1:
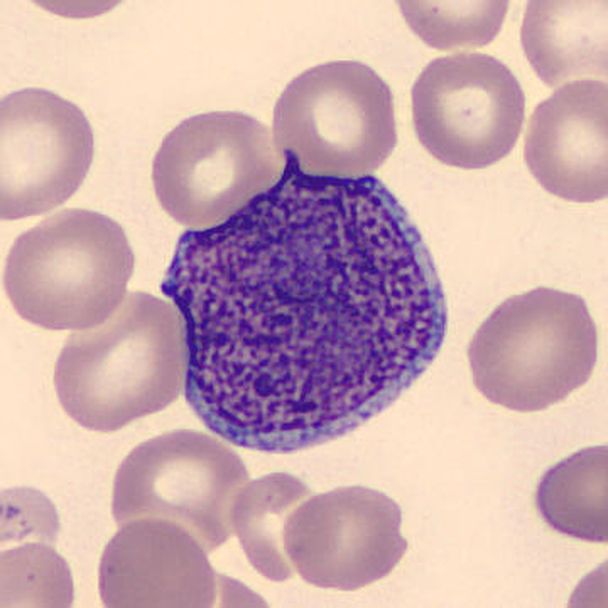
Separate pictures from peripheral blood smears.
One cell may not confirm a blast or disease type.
Myeloblast.
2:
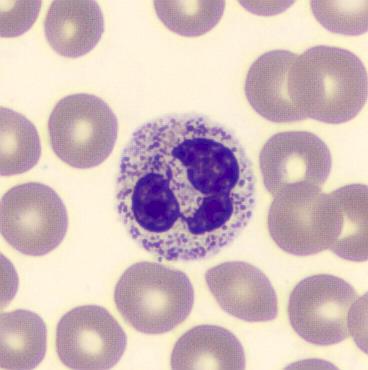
Neutrophil.
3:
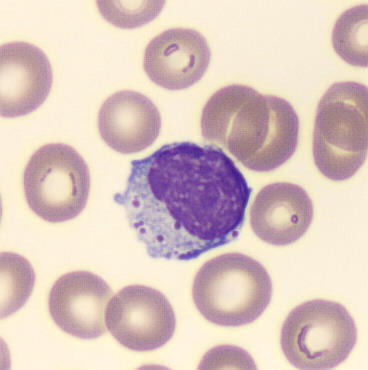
Large granular lymphocyte.
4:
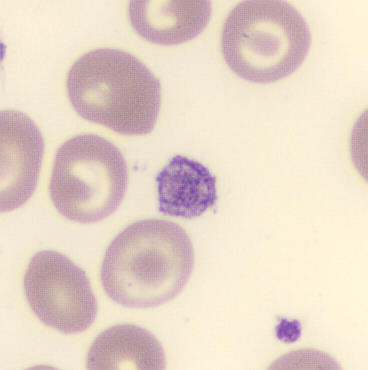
Giant platelet.